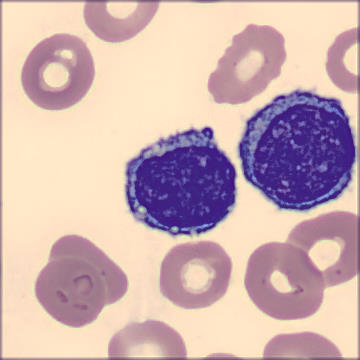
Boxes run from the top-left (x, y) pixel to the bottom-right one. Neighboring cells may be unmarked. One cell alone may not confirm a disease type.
Peripheral blood smear.
(124, 125) to (238, 236): lymphocyte